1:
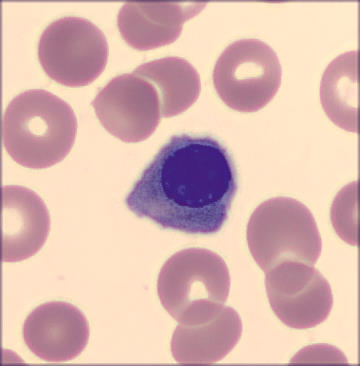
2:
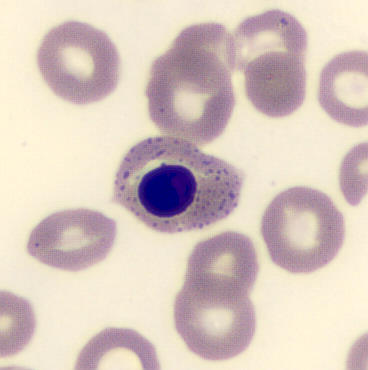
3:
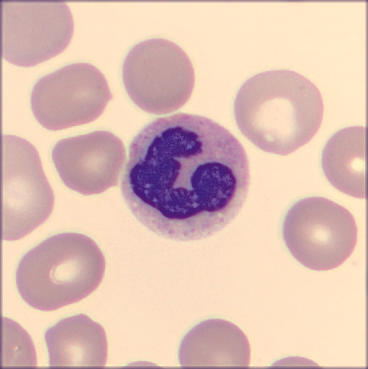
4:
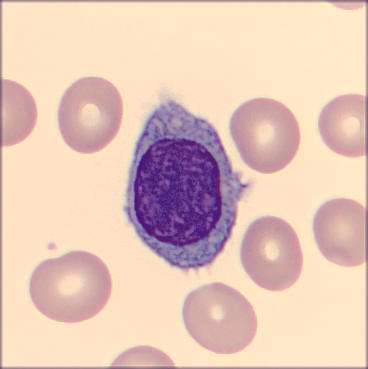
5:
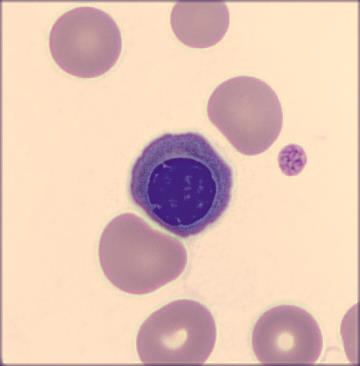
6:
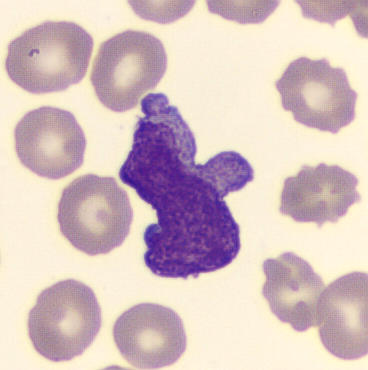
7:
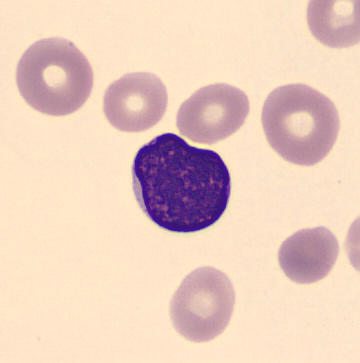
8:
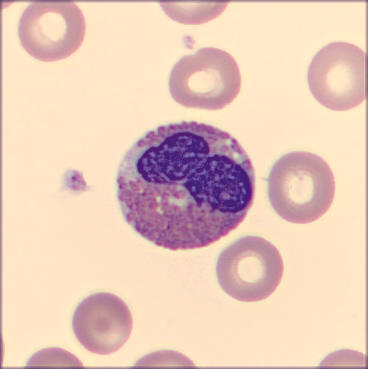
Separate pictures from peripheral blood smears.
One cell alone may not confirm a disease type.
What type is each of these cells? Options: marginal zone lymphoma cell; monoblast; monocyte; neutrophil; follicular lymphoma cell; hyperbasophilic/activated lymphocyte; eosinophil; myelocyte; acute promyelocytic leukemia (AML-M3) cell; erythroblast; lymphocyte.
1: erythroblast
2: erythroblast
3: neutrophil
4: marginal zone lymphoma cell
5: erythroblast
6: acute promyelocytic leukemia (AML-M3) cell
7: lymphocyte
8: eosinophil